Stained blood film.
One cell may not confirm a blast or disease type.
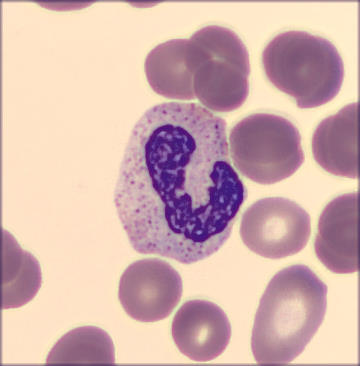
Classified as a neutrophil.